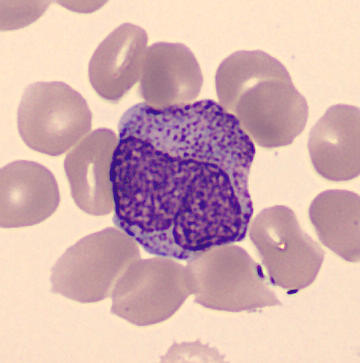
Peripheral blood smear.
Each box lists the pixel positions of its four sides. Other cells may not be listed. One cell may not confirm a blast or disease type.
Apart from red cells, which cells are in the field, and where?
Metamyelocyte: left=106, top=97, right=257, bottom=260